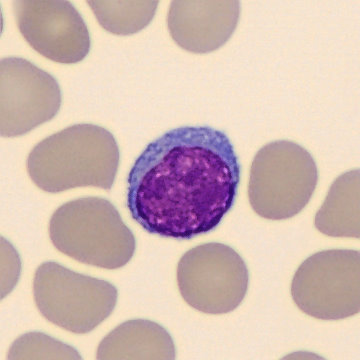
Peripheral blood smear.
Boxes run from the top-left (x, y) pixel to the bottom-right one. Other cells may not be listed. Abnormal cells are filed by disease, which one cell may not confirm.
(124, 121) to (243, 243): chronic lymphocytic leukemia cell